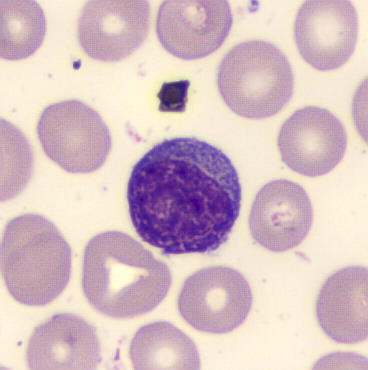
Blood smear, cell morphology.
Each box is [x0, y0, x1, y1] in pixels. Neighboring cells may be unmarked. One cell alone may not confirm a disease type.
Lymphoblast: [125, 134, 243, 258]